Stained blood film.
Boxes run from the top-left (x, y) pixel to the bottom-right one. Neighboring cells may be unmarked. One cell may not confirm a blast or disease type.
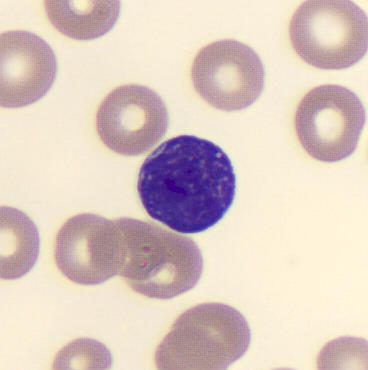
(135, 131) to (240, 234): lymphoblast